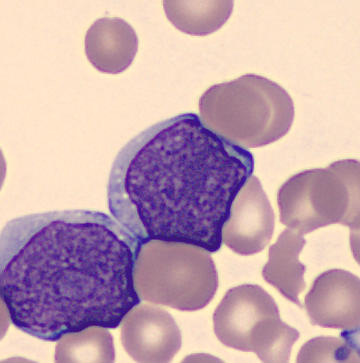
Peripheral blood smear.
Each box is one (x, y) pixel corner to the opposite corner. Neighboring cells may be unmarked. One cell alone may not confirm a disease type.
Lymphoblast: (0, 207) to (140, 343)
Lymphoblast: (106, 112) to (254, 253)